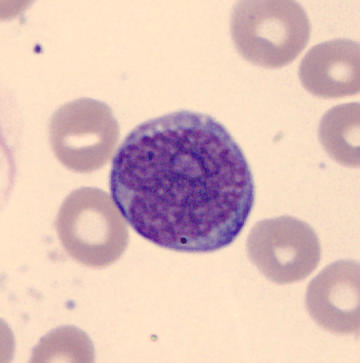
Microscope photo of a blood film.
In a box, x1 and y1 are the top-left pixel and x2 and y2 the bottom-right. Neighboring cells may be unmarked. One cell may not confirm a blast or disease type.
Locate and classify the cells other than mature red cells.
Lymphoblast: x1=107 y1=108 x2=256 y2=256